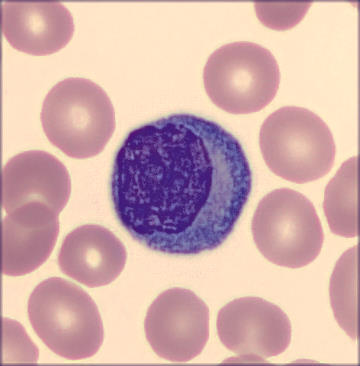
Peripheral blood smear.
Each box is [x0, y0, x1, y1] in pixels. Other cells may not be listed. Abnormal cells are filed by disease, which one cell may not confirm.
[108, 110, 254, 259]: hyperbasophilic/activated lymphocyte